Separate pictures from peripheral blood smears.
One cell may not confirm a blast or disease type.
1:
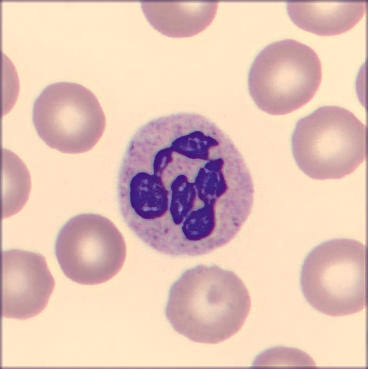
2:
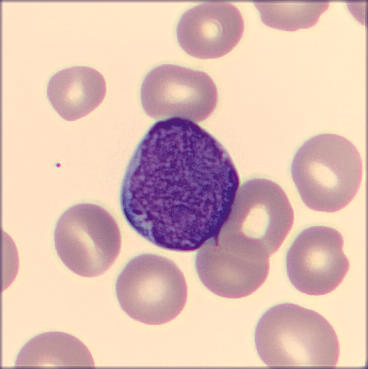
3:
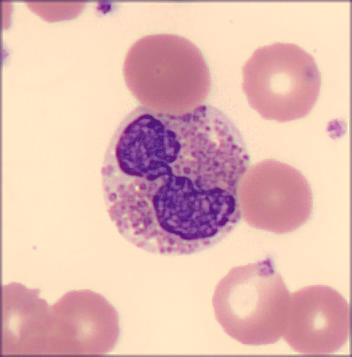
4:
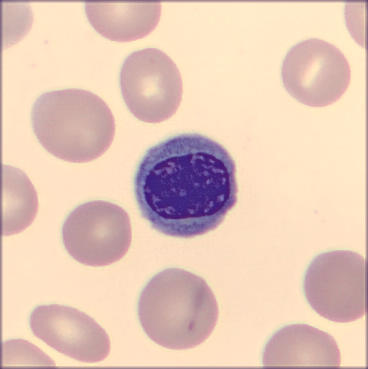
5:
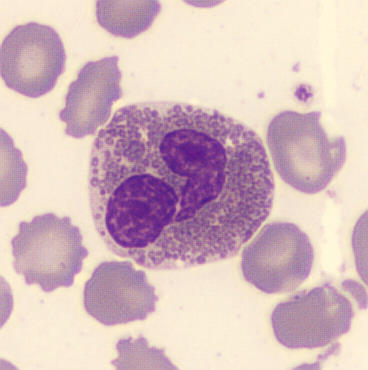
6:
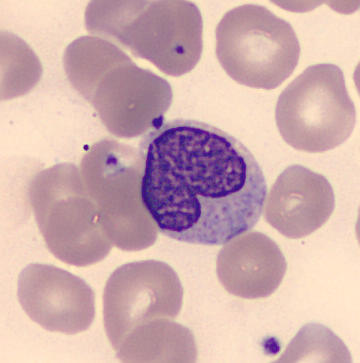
1: neutrophil
2: lymphoblast
3: eosinophil
4: erythroblast
5: eosinophil
6: metamyelocyte